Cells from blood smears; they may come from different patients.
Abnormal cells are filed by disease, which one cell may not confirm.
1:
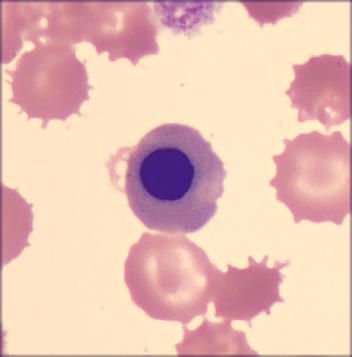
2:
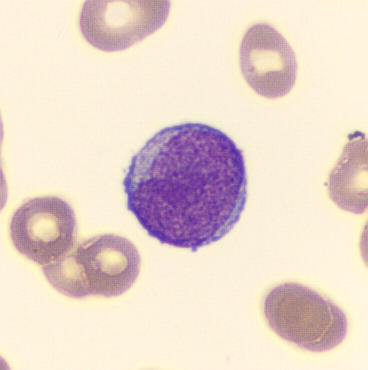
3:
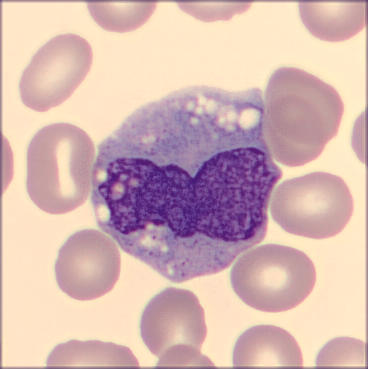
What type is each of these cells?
1: erythroblast
2: acute promyelocytic leukemia (AML-M3) cell
3: monocyte